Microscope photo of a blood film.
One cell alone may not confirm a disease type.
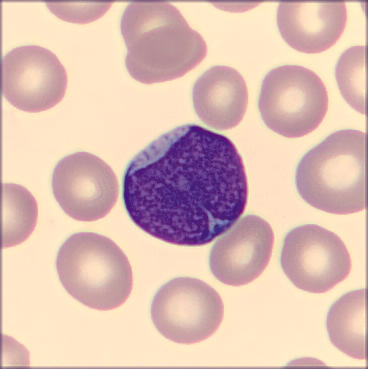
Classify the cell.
Lymphoblast.